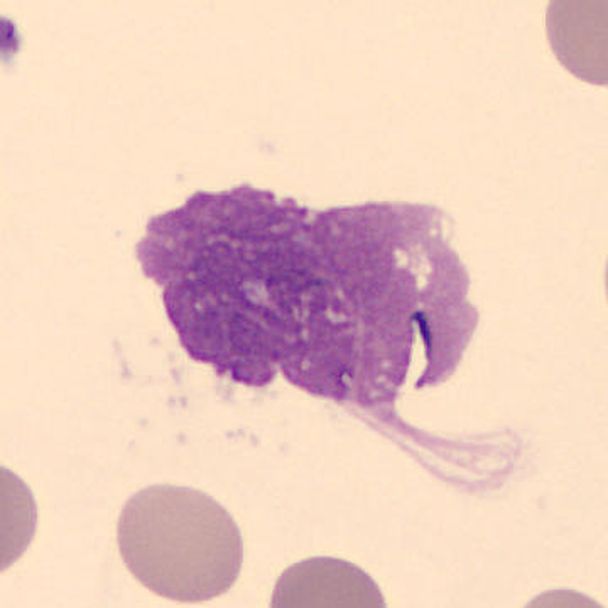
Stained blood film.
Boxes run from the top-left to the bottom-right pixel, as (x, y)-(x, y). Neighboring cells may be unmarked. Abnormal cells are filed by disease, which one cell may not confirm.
Lysed cell: (139, 185)-(468, 410)